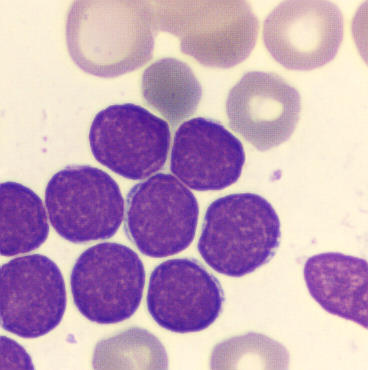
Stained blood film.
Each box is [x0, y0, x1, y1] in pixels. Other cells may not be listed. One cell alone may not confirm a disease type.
Follicular lymphoma cell: [0, 179, 52, 258]
Follicular lymphoma cell: [0, 243, 74, 339]
Follicular lymphoma cell: [43, 163, 123, 243]
Follicular lymphoma cell: [59, 229, 156, 331]
Follicular lymphoma cell: [85, 101, 172, 180]
Follicular lymphoma cell: [108, 255, 231, 332]
Follicular lymphoma cell: [169, 116, 246, 192]
Follicular lymphoma cell: [202, 190, 284, 267]
8 cells are marked: follicular lymphoma cell (8).